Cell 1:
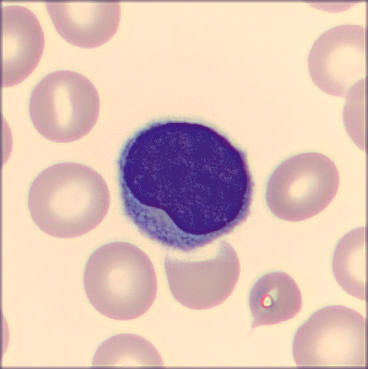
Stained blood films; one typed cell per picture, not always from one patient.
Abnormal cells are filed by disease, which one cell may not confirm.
Sézary cell.
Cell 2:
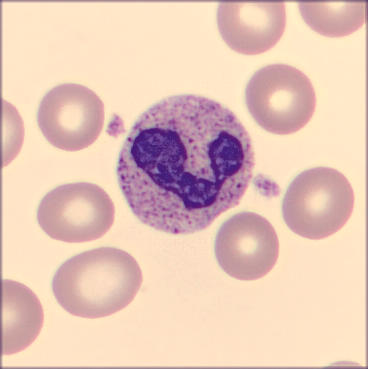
Neutrophil.
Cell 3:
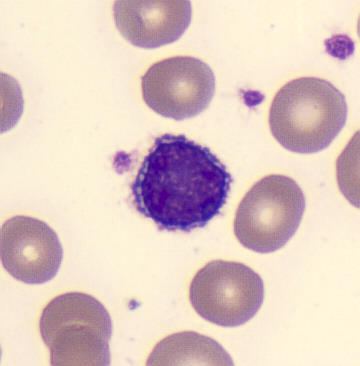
Lymphocyte.
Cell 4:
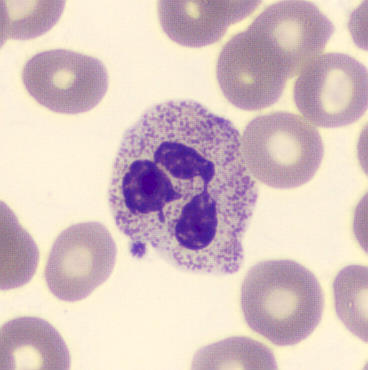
Neutrophil.